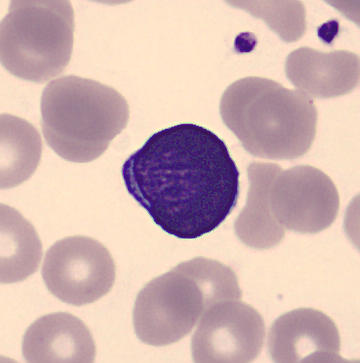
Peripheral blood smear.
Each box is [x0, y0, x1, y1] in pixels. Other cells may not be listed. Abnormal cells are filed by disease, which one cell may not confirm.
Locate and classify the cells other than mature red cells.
Sézary cell: [122, 121, 240, 240]